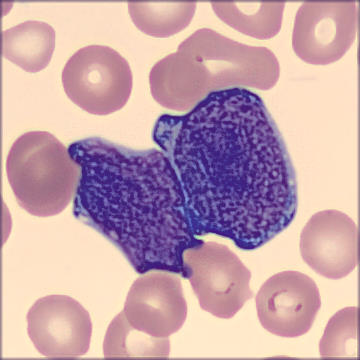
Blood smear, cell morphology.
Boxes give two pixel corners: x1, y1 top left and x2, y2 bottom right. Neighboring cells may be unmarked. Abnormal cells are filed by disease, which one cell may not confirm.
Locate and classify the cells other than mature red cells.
Lymphoblast: x1=60 y1=140 x2=171 y2=280
Lymphoblast: x1=151 y1=82 x2=277 y2=218